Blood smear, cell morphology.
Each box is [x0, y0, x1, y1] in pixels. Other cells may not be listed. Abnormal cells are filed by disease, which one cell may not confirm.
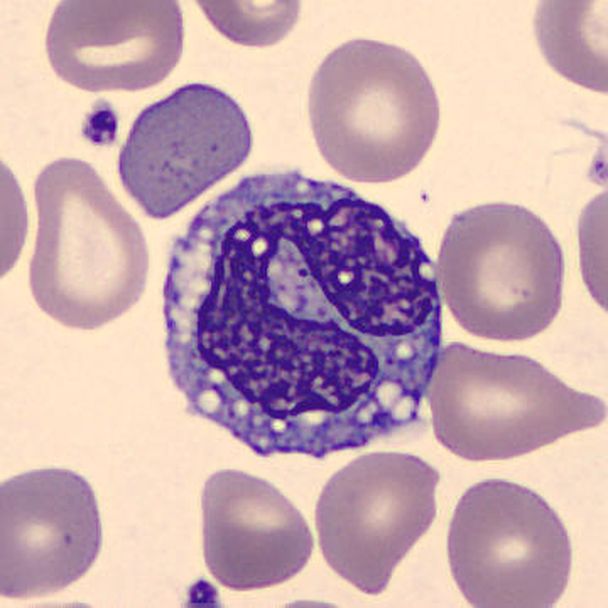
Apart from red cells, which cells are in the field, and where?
Monocyte: [156, 166, 438, 459]